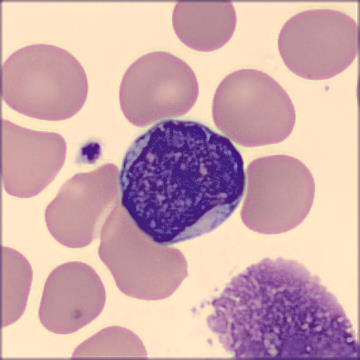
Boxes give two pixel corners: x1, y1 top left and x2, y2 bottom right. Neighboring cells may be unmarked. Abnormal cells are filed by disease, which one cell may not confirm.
Peripheral blood smear.
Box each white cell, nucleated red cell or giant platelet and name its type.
Chronic lymphocytic leukemia cell: x1=119 y1=117 x2=247 y2=246
Lysed cell: x1=201 y1=239 x2=350 y2=360